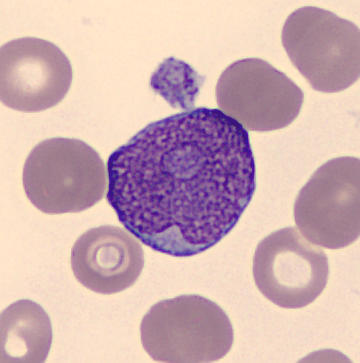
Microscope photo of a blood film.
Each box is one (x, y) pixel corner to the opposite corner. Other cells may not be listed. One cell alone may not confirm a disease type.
Myeloblast: (104, 108) to (258, 259)